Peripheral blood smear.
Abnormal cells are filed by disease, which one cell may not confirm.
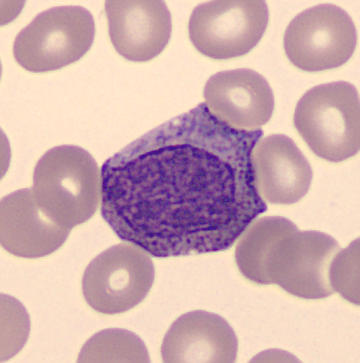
The cell is a myelocyte.